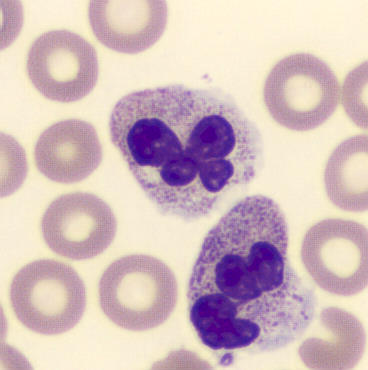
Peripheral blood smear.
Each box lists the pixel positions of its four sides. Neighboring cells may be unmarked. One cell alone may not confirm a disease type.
Neutrophil: left=107, top=81, right=262, bottom=223
Neutrophil: left=183, top=194, right=316, bottom=354